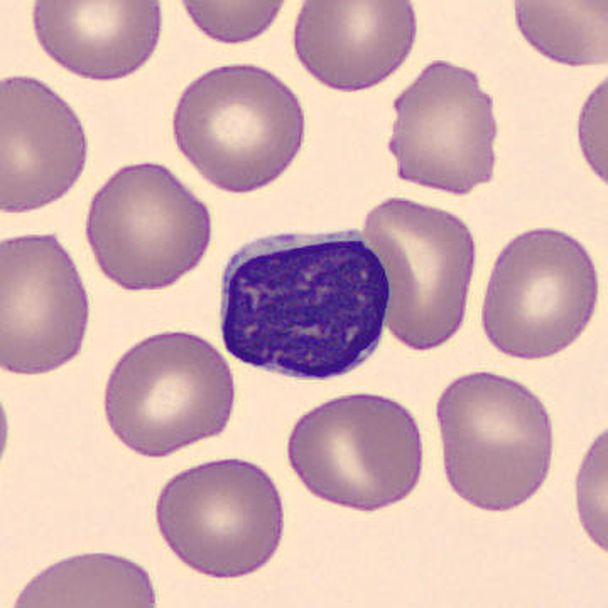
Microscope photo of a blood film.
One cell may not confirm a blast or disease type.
Chronic lymphocytic leukemia cell.